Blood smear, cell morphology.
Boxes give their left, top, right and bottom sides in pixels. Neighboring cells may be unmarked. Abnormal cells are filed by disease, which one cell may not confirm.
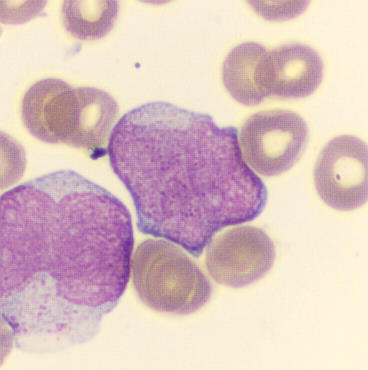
Acute promyelocytic leukemia (AML-M3) cell: left=0, top=167, right=136, bottom=357
Acute promyelocytic leukemia (AML-M3) cell: left=107, top=99, right=266, bottom=255